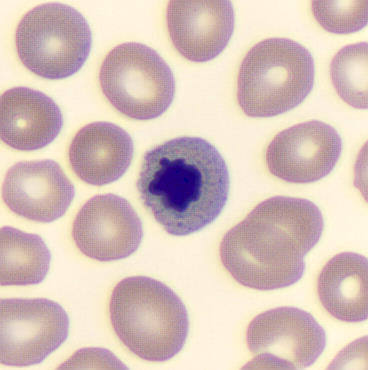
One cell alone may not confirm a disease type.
Stained blood film.
Classified as an erythroblast.